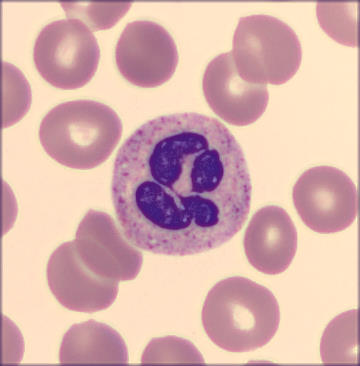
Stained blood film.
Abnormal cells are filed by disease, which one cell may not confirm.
This is a neutrophil.